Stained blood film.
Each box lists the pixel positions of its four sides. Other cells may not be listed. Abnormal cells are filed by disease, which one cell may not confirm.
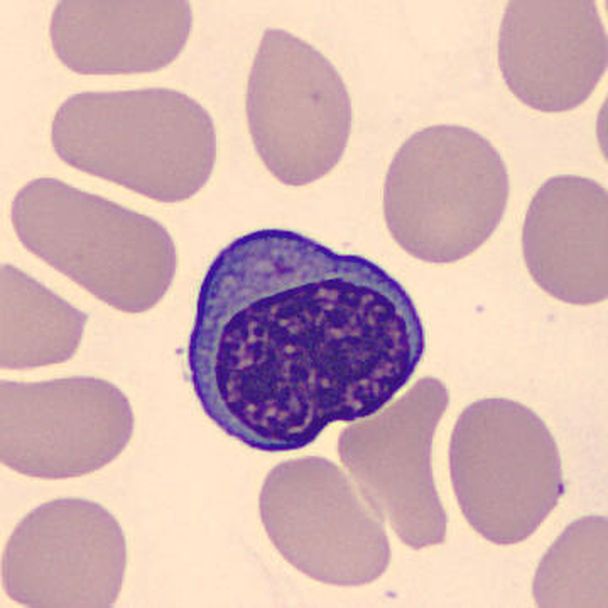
left=183, top=226, right=426, bottom=457: marginal zone lymphoma cell